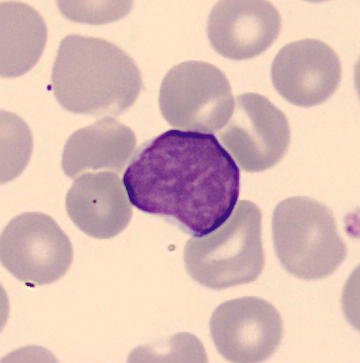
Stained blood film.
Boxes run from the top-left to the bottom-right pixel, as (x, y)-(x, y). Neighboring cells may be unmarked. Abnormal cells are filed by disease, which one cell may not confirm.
(121, 125)-(240, 236): follicular lymphoma cell